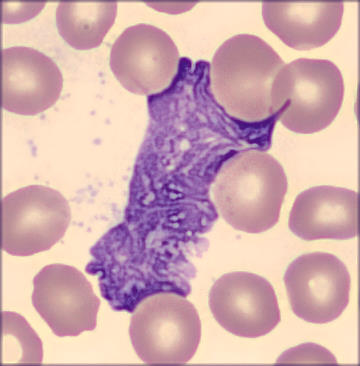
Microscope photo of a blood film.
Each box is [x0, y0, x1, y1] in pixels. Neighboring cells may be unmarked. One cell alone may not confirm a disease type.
Lysed cell: [98, 57, 268, 313]